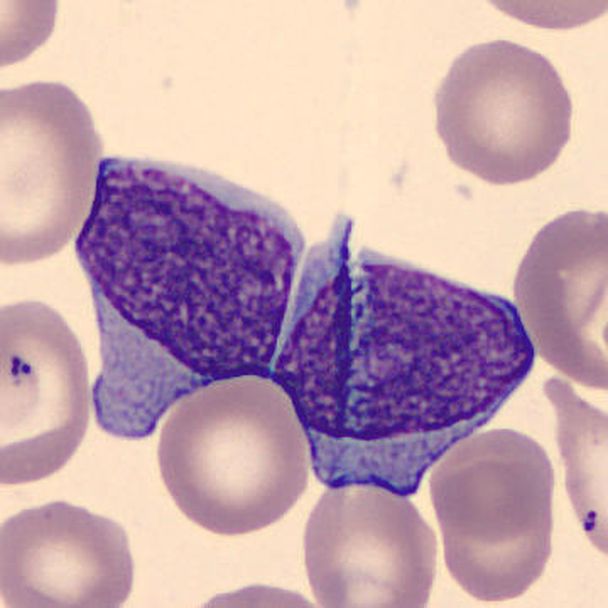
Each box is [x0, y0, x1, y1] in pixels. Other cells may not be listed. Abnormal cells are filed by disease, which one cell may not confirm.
Blood smear, cell morphology.
[72, 153, 305, 441]: myeloblast
[276, 229, 536, 495]: myeloblast